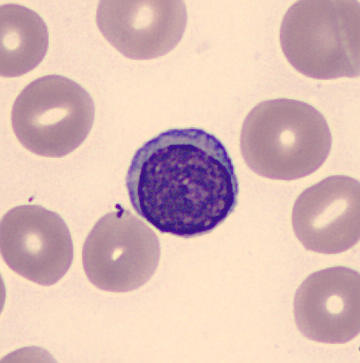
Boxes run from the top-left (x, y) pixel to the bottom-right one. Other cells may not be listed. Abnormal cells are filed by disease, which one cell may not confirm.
Stained blood film.
Chronic lymphocytic leukemia cell: (126, 125) to (239, 237)